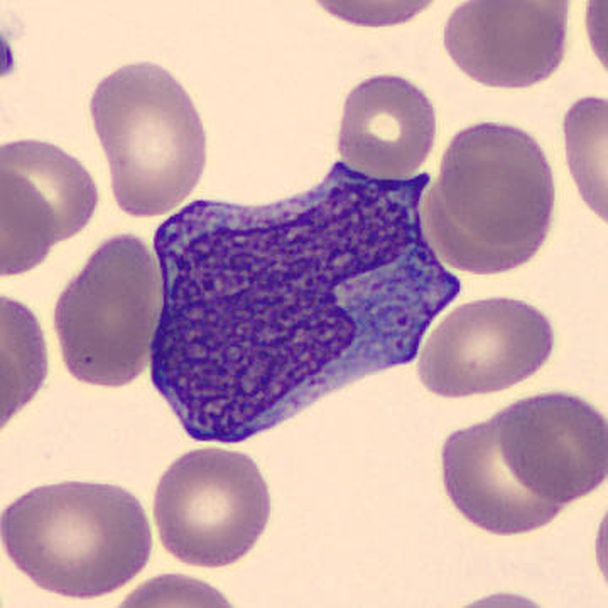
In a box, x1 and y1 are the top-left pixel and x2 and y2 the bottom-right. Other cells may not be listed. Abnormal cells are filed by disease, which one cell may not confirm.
Peripheral blood smear.
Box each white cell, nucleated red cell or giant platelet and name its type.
Hyperbasophilic/activated lymphocyte: x1=145 y1=160 x2=454 y2=446